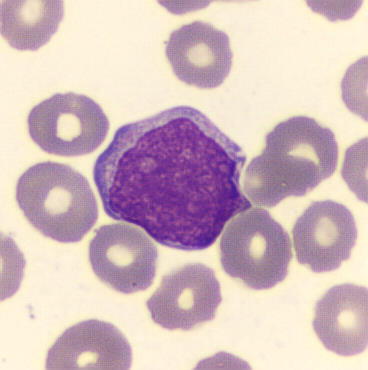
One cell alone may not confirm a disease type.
Stained blood film.
Classified as a monoblast.